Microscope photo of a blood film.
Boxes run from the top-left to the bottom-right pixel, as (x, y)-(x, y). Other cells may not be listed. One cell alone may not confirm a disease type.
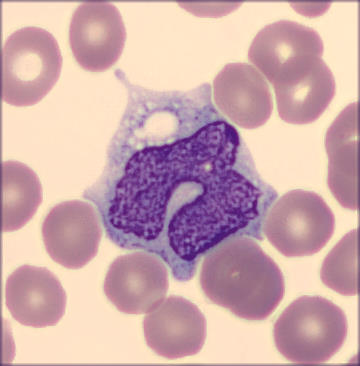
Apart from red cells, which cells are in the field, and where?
Monocyte: (84, 81)-(270, 280)